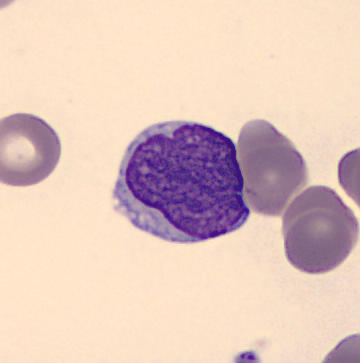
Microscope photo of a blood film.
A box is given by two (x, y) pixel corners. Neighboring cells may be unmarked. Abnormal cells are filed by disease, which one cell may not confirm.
Lymphoblast: (111, 118)-(249, 245)